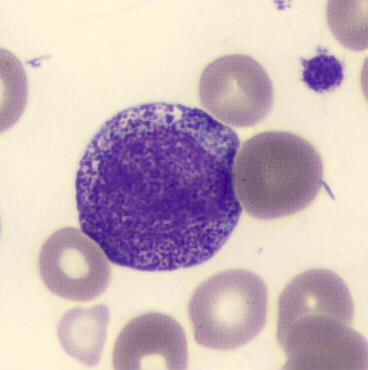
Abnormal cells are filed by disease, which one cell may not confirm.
Peripheral blood smear.
This is a promyelocyte.